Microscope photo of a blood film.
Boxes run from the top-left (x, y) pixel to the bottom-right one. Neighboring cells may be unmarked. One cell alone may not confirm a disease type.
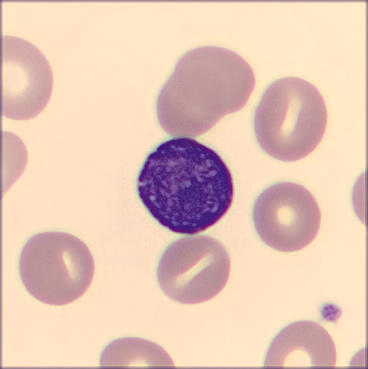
Lymphoblast: (134, 135) to (234, 234)